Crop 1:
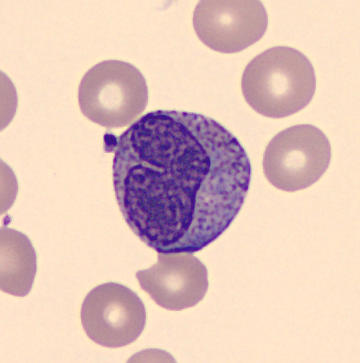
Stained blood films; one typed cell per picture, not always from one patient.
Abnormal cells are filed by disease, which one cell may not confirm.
Metamyelocyte.
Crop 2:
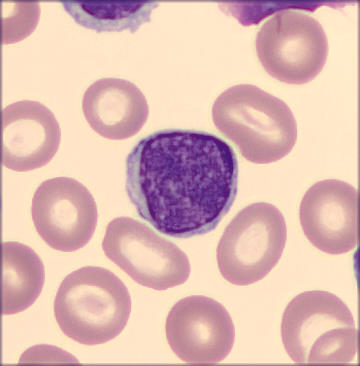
Chronic lymphocytic leukemia cell.
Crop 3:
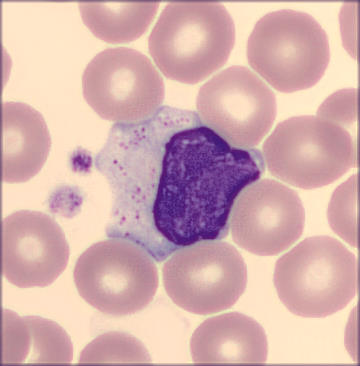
Large granular lymphocyte.